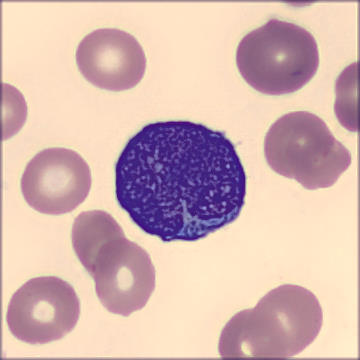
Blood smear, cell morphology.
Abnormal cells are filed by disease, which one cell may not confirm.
Undifferentiated blast.